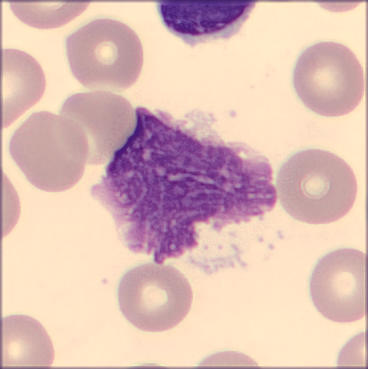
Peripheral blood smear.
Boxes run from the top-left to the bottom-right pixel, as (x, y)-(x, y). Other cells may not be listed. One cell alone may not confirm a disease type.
(95, 105)-(276, 268): lysed cell